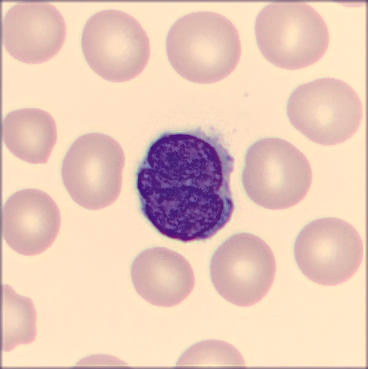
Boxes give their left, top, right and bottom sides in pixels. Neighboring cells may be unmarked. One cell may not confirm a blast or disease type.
Microscope photo of a blood film.
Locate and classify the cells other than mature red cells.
Sézary cell: left=133, top=126, right=235, bottom=242